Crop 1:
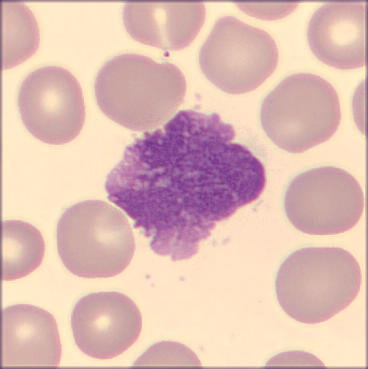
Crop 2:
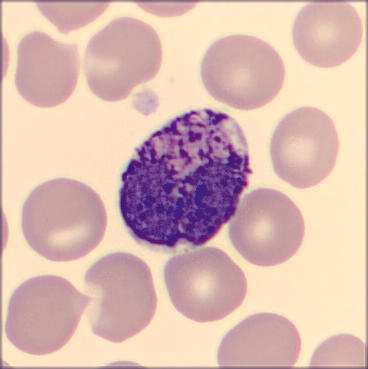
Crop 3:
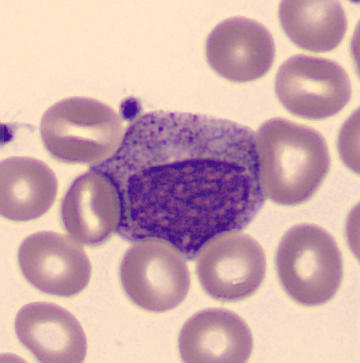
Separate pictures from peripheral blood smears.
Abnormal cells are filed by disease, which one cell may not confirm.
Crop 1: lysed cell
Crop 2: basophil
Crop 3: myelocyte